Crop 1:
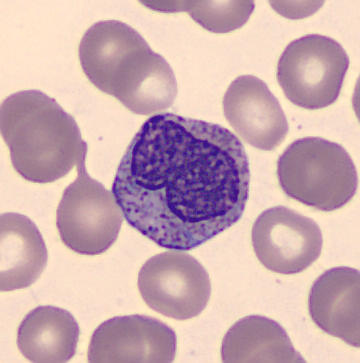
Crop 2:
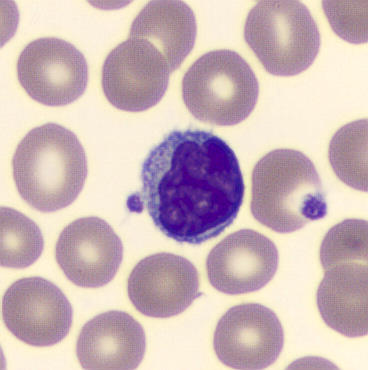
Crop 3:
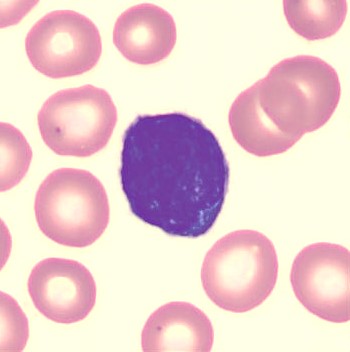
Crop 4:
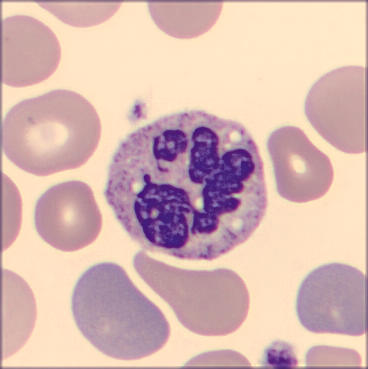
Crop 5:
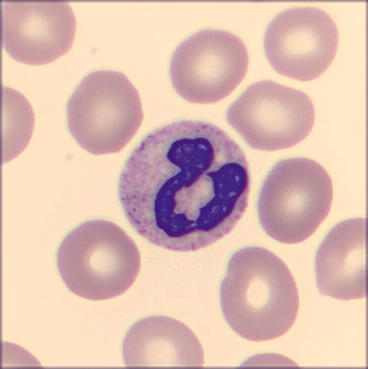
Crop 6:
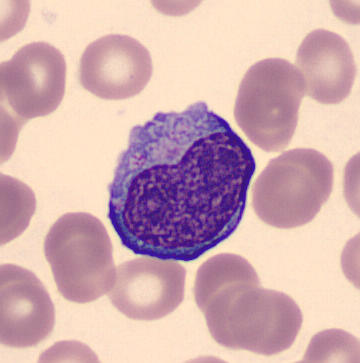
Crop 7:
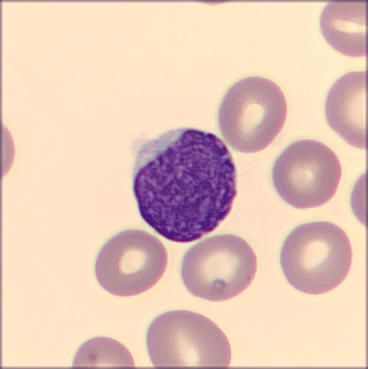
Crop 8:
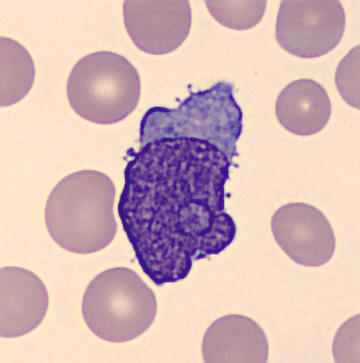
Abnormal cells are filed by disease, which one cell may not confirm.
Stained blood films; one typed cell per picture, not always from one patient.
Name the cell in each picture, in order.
Crop 1: metamyelocyte
Crop 2: lymphocyte
Crop 3: Sézary cell
Crop 4: neutrophil
Crop 5: neutrophil
Crop 6: hyperbasophilic/activated lymphocyte
Crop 7: lymphoblast
Crop 8: mantle cell lymphoma cell